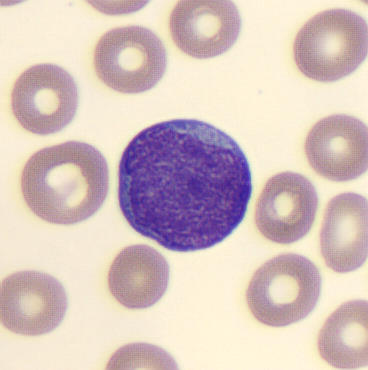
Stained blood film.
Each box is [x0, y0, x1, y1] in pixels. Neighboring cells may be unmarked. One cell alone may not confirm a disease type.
[113, 116, 256, 255]: myeloblast